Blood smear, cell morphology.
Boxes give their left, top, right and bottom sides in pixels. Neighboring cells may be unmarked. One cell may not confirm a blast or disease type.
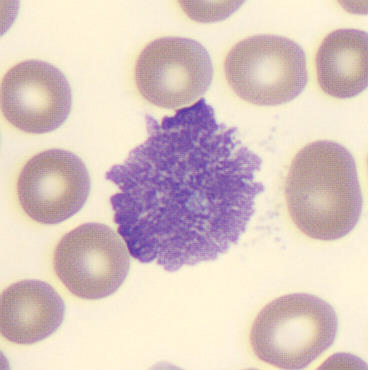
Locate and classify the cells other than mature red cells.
Lysed cell: left=104, top=98, right=266, bottom=274